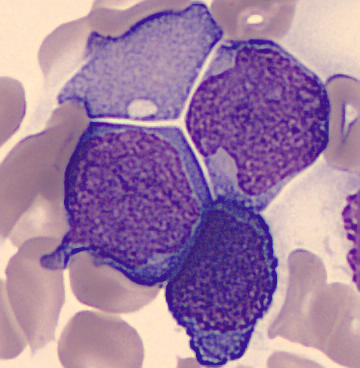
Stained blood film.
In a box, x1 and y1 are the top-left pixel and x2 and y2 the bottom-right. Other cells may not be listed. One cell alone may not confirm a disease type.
Myeloblast: x1=42 y1=112 x2=182 y2=289
Myeloblast: x1=164 y1=199 x2=281 y2=366
Myeloblast: x1=184 y1=35 x2=331 y2=211
3 cells are marked: myeloblast (3).